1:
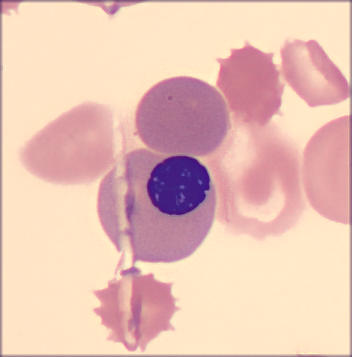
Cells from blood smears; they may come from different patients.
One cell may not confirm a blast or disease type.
Erythroblast.
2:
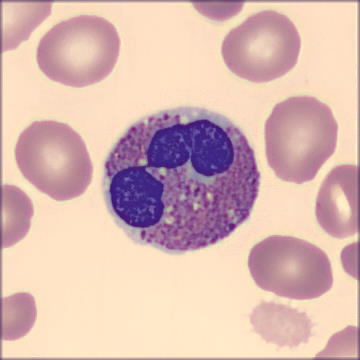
Eosinophil.
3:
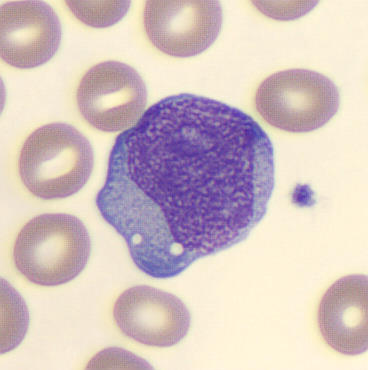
Myeloblast.